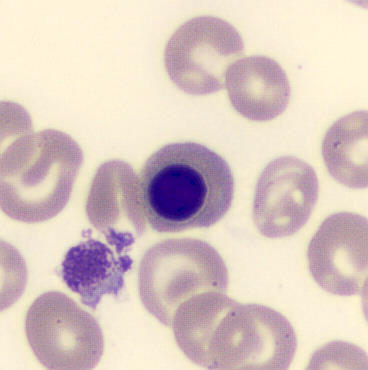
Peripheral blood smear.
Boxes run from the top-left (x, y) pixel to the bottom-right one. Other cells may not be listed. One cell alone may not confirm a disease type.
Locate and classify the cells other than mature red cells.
Erythroblast: (140, 138) to (235, 234)